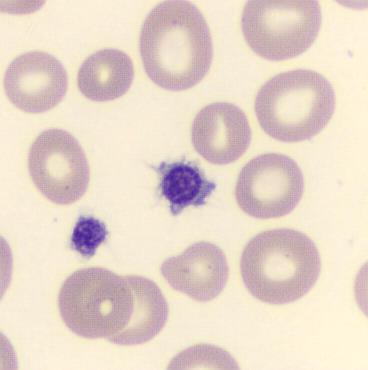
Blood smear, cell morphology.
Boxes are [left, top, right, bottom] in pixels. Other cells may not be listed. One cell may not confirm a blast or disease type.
Giant platelet: [154, 158, 215, 217]